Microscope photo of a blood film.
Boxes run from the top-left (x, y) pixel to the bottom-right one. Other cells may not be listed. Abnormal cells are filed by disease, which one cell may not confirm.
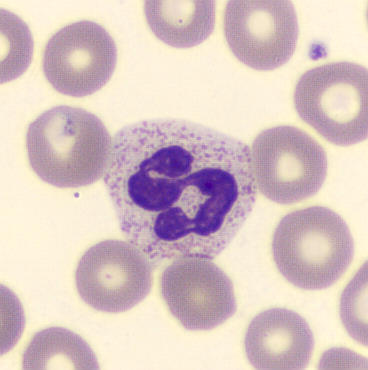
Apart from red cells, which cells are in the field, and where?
Neutrophil: (101, 117) to (258, 264)